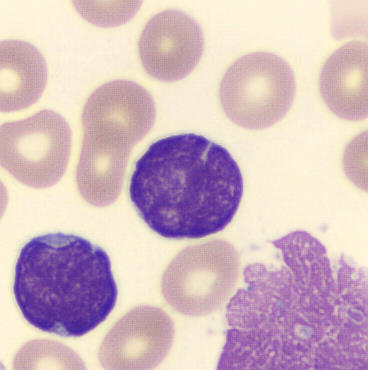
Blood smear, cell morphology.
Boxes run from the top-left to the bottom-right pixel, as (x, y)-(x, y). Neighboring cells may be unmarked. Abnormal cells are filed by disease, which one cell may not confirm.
3 cells are marked: mantle cell lymphoma cell (2) and lysed cell (1).
Mantle cell lymphoma cell: (11, 228)-(120, 338)
Mantle cell lymphoma cell: (127, 129)-(246, 242)
Lysed cell: (221, 236)-(349, 370)